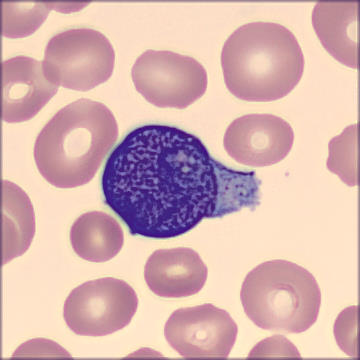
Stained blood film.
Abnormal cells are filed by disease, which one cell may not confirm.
The cell is a lymphoblast.